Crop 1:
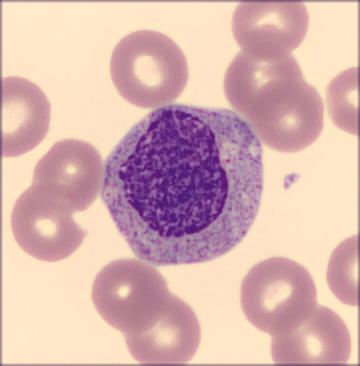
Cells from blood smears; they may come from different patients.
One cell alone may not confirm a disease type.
Myelocyte.
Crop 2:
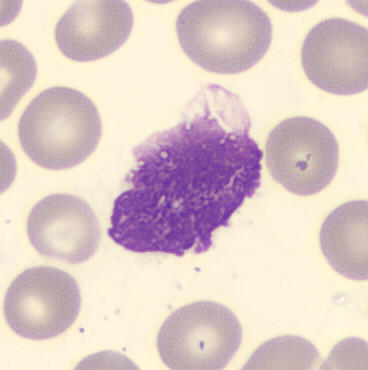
Lysed cell.
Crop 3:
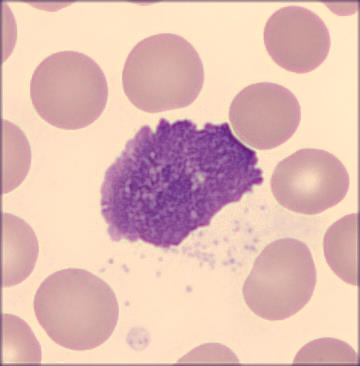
Lysed cell.
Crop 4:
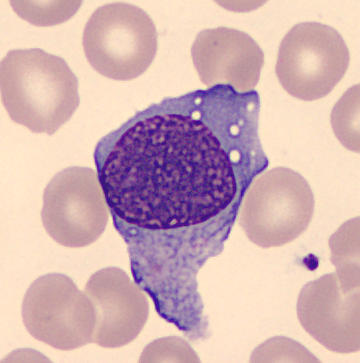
Hyperbasophilic/activated lymphocyte.